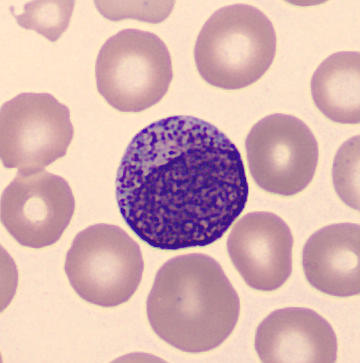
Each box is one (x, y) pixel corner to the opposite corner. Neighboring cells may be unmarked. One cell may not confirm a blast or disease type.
Blood smear, cell morphology.
Promyelocyte: (112, 113) to (250, 253)